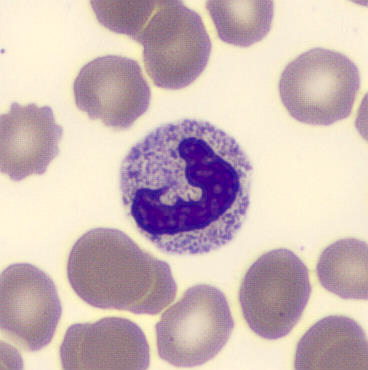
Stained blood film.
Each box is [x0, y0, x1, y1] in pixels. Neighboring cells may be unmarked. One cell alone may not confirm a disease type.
Neutrophil: [117, 115, 257, 260]